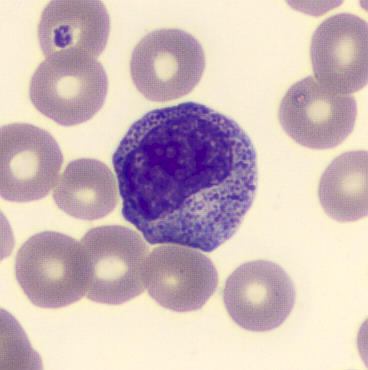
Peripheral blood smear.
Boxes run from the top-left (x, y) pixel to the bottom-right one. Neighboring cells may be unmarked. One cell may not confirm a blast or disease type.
(110, 99) to (261, 255): promyelocyte